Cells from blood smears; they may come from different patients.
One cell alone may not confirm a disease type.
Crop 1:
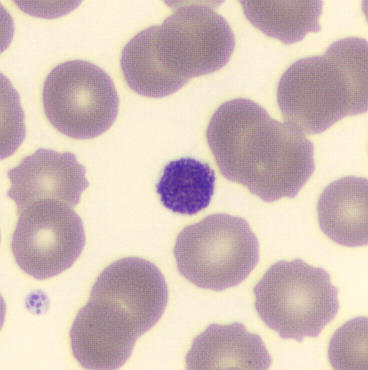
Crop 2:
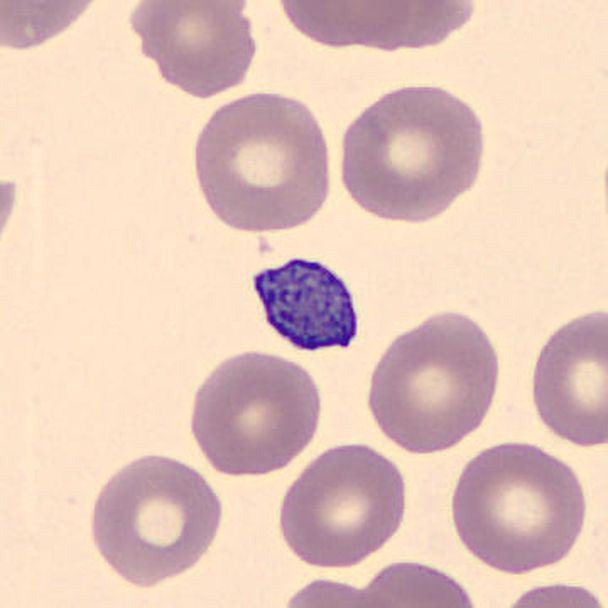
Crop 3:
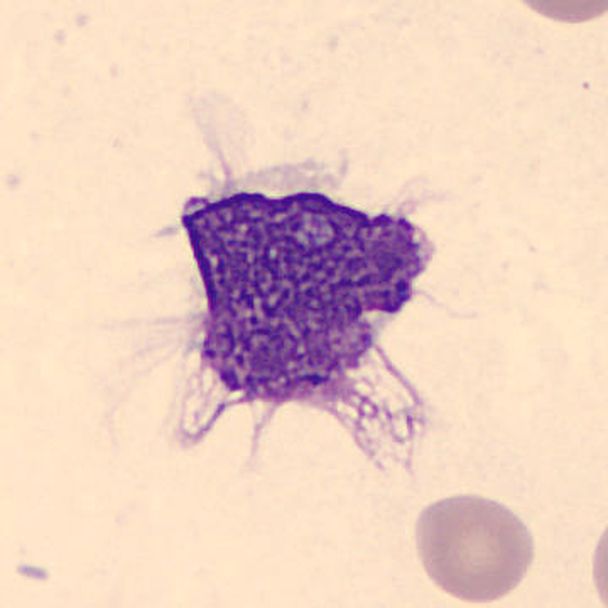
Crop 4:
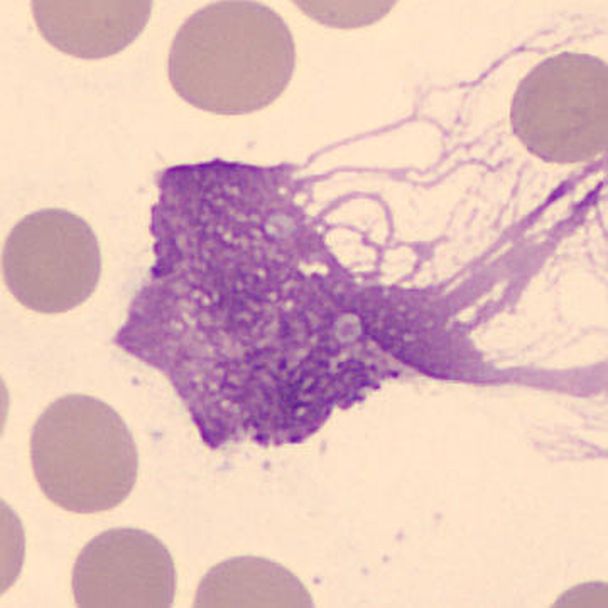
Crop 1: giant platelet
Crop 2: giant platelet
Crop 3: lysed cell
Crop 4: lysed cell